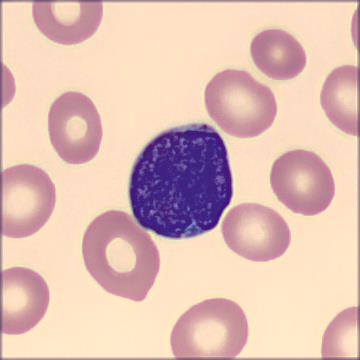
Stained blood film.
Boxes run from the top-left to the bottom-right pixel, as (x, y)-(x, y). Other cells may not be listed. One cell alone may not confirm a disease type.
(127, 120)-(234, 241): undifferentiated blast